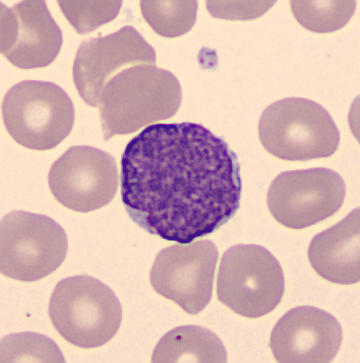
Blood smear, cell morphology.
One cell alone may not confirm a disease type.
Mantle cell lymphoma cell.